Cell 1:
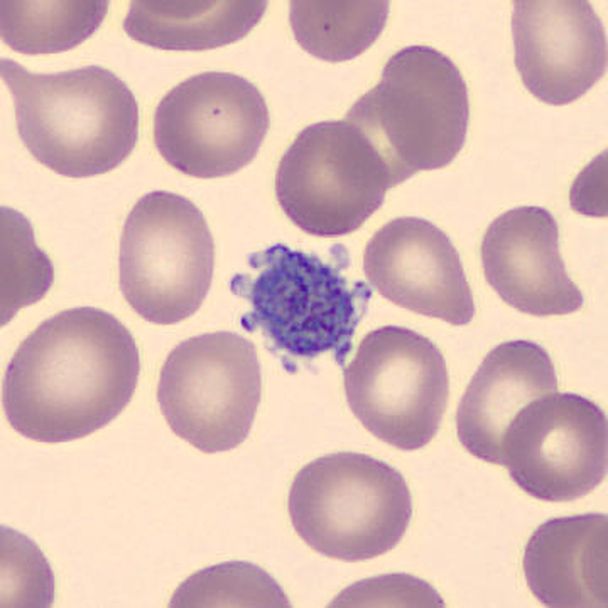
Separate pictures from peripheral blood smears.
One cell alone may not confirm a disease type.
Giant platelet.
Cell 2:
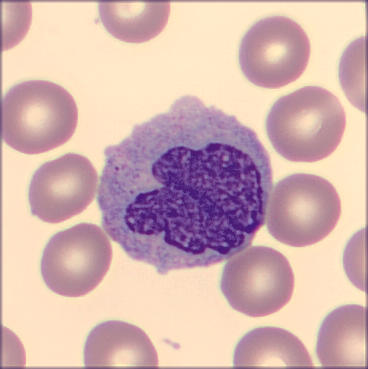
Monocyte.
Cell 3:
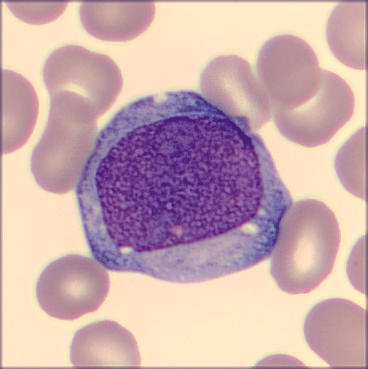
Myeloblast.
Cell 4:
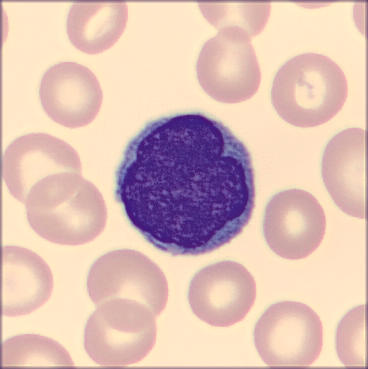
Sézary cell.